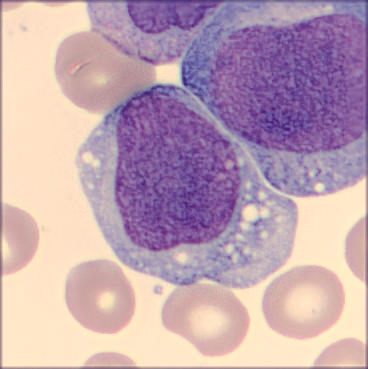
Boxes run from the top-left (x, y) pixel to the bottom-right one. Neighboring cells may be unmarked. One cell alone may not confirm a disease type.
Peripheral blood smear.
Monoblast: (80, 84) to (295, 292)
Monoblast: (179, 3) to (363, 198)